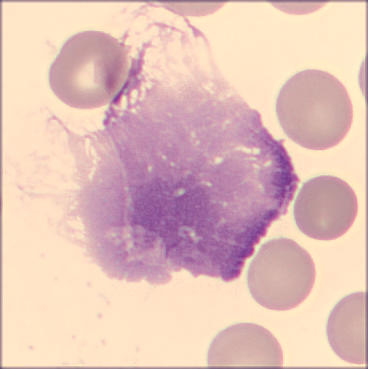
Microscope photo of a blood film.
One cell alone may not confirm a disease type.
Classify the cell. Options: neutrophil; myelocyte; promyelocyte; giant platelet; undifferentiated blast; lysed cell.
Lysed cell.